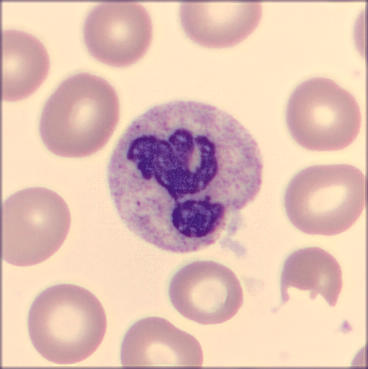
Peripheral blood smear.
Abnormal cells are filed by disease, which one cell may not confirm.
Cell type: neutrophil.